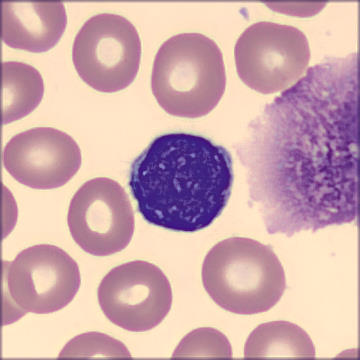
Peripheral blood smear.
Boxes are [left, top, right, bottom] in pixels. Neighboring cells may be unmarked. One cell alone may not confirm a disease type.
Chronic lymphocytic leukemia cell: [127, 130, 235, 233]
Lysed cell: [234, 47, 360, 227]